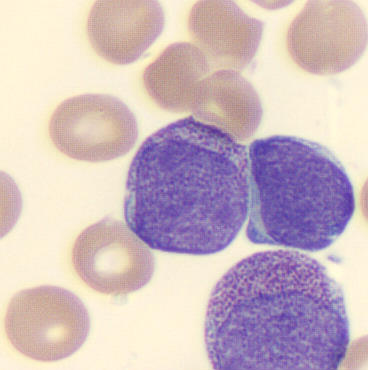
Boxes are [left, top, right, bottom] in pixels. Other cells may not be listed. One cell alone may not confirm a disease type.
Stained blood film.
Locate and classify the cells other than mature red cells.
Myeloblast: [122, 115, 253, 259]
Myeloblast: [193, 280, 360, 370]
Myeloblast: [244, 130, 356, 254]
3 cells are marked: myeloblast (3).